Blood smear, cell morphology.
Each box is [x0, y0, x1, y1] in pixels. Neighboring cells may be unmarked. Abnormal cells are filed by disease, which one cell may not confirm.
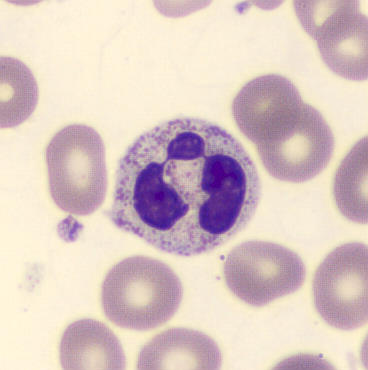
Neutrophil: [108, 115, 261, 259]